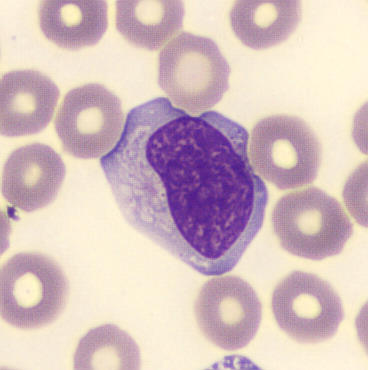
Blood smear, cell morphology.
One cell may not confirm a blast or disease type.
Cell type: hyperbasophilic/activated lymphocyte.